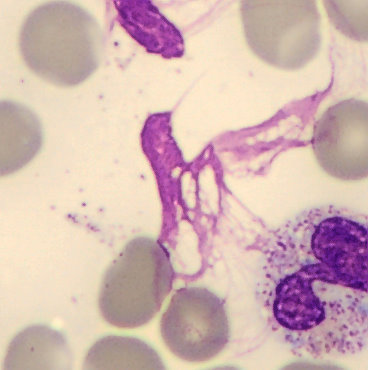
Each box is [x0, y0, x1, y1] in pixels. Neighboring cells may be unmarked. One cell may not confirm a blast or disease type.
Stained blood film.
Lysed cell: [111, 62, 273, 285]